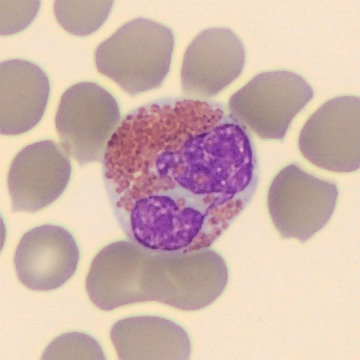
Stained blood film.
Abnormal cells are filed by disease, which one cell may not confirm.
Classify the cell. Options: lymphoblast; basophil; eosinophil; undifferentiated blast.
Eosinophil.